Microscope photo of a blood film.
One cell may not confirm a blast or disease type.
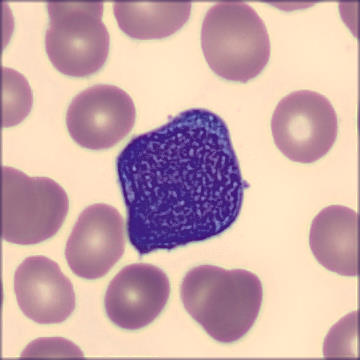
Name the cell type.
Acute promyelocytic leukemia (AML-M3) cell.